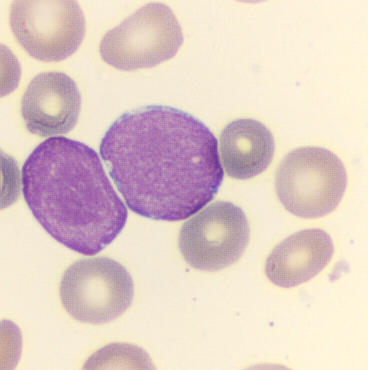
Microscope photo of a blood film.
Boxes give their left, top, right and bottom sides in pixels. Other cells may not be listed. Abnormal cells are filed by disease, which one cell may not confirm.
left=20, top=134, right=128, bottom=257: lymphoblast
left=100, top=100, right=224, bottom=222: lymphoblast